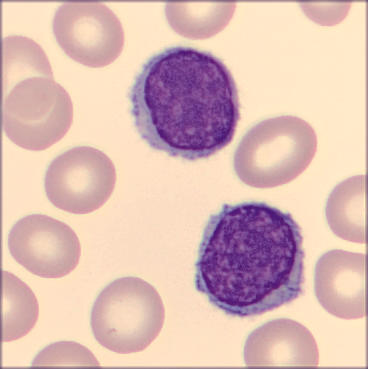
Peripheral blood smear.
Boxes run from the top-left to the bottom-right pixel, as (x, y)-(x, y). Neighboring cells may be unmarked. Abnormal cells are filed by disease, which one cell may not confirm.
(127, 44)-(242, 163): marginal zone lymphoma cell
(192, 198)-(307, 319): marginal zone lymphoma cell